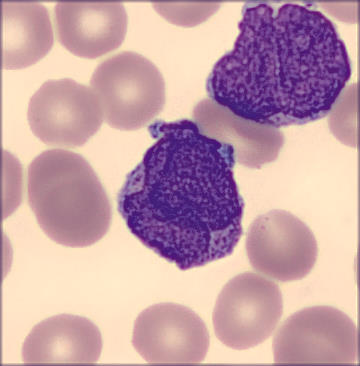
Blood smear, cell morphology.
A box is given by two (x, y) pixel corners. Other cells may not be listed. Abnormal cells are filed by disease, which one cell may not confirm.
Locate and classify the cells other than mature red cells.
Acute promyelocytic leukemia (AML-M3) cell: (117, 116)-(245, 272)
Acute promyelocytic leukemia (AML-M3) cell: (205, 1)-(352, 129)